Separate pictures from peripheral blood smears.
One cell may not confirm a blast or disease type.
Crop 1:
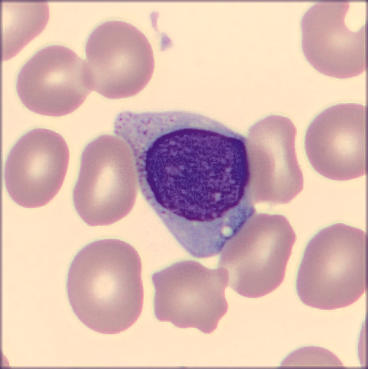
Large granular lymphocyte.
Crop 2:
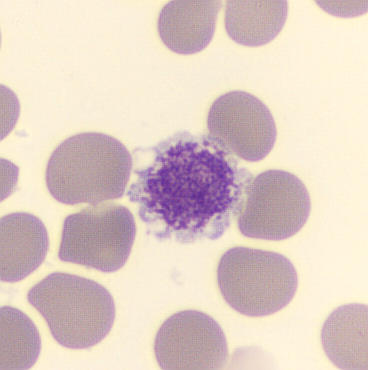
Giant platelet.
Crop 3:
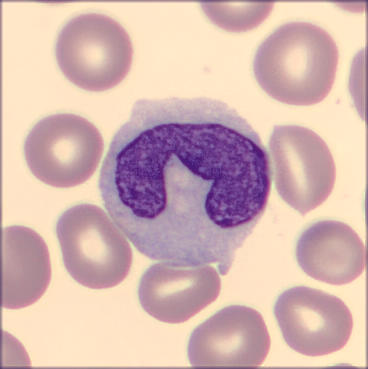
Monocyte.